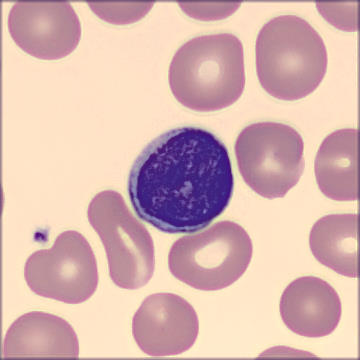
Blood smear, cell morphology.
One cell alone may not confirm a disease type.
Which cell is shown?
This is a chronic lymphocytic leukemia cell.